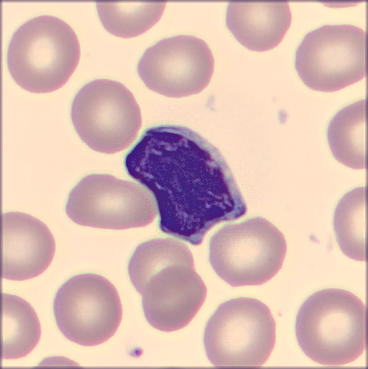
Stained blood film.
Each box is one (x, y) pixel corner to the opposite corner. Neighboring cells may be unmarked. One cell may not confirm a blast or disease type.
Chronic lymphocytic leukemia cell: (125, 122) to (246, 244)